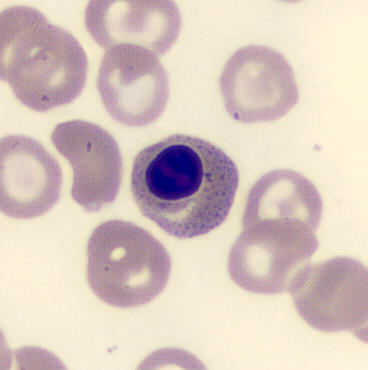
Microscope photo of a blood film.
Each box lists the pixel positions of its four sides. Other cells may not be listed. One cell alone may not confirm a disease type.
left=130, top=132, right=239, bottom=240: erythroblast